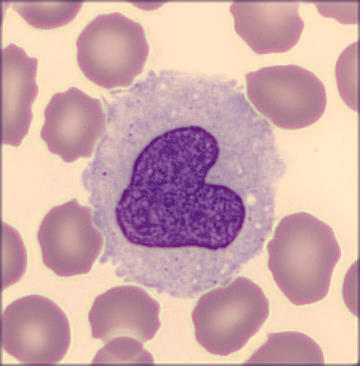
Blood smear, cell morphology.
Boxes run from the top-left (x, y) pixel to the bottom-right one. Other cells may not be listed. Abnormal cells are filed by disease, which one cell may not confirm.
Monocyte: (85, 62) to (282, 304)